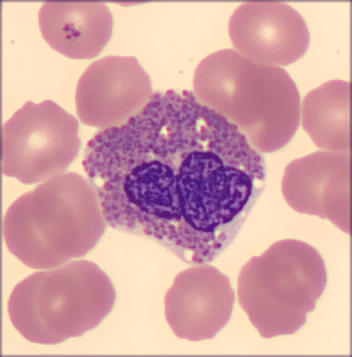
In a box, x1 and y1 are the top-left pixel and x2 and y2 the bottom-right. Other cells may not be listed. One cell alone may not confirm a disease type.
Blood smear, cell morphology.
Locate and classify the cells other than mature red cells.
Eosinophil: x1=82 y1=87 x2=263 y2=269